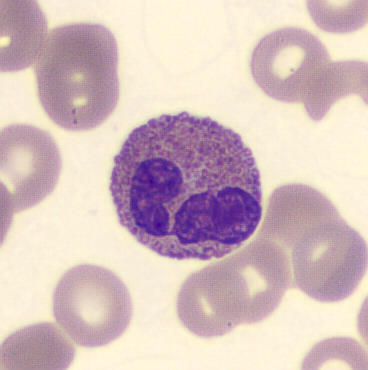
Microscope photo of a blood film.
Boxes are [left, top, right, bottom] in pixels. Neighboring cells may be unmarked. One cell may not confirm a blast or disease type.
Eosinophil: [107, 109, 264, 263]